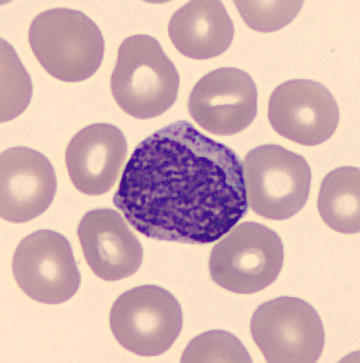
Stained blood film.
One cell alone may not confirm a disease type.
The cell is a myelocyte.